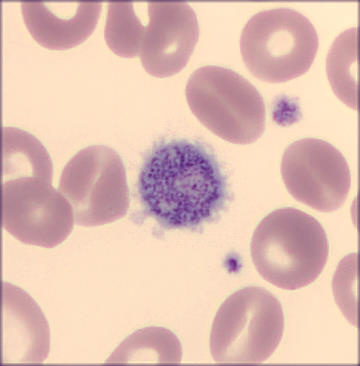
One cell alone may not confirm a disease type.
Microscope photo of a blood film.
Giant platelet.